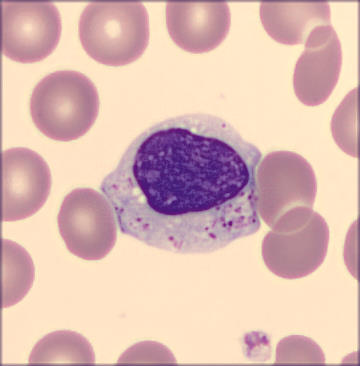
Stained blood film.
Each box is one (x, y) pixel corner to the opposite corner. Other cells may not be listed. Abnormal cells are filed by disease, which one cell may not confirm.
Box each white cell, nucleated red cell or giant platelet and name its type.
Large granular lymphocyte: (101, 111) to (262, 258)